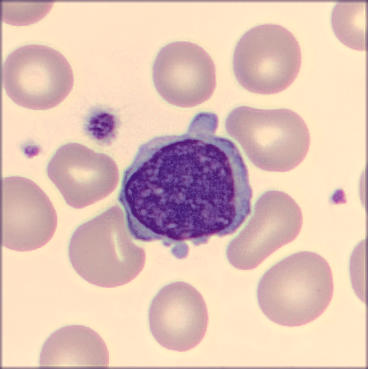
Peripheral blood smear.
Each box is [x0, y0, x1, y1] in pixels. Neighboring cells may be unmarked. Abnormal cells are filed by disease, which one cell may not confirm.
Chronic lymphocytic leukemia cell: [121, 111, 252, 248]